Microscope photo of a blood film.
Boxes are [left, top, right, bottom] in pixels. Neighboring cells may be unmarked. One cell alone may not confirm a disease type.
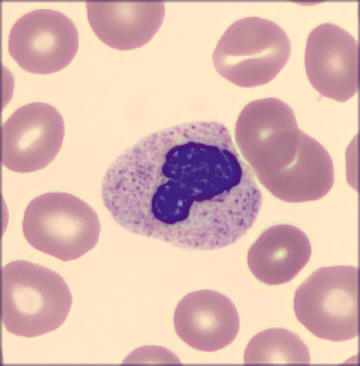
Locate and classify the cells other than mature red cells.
Neutrophil: [99, 119, 260, 253]